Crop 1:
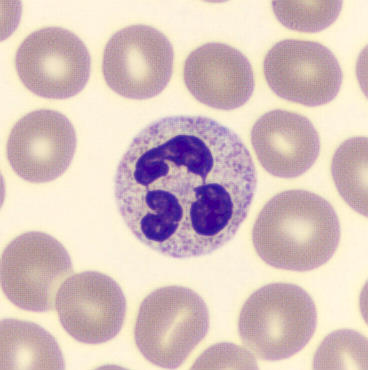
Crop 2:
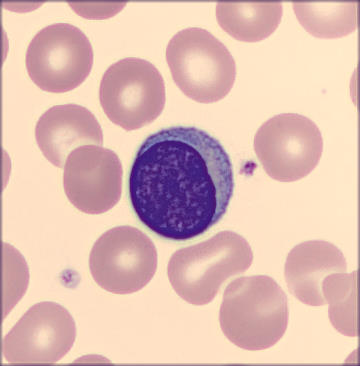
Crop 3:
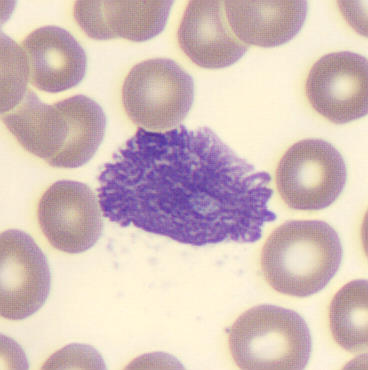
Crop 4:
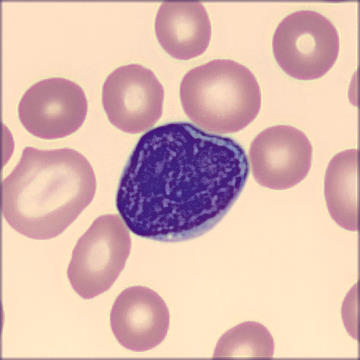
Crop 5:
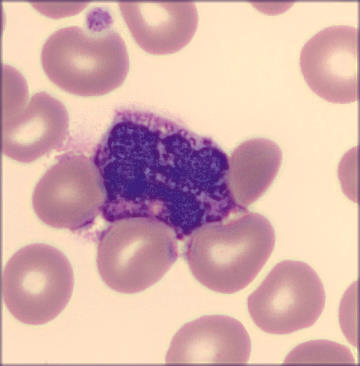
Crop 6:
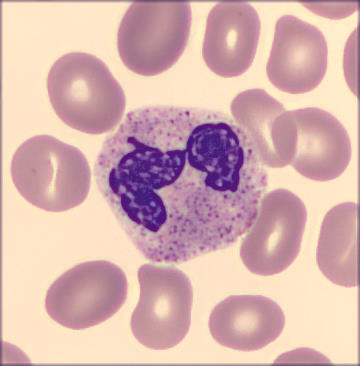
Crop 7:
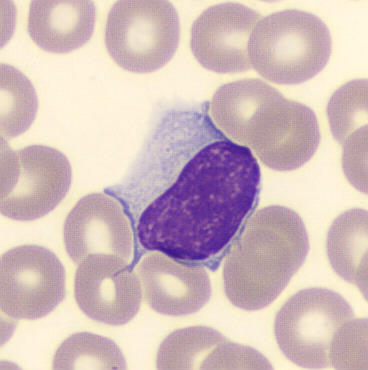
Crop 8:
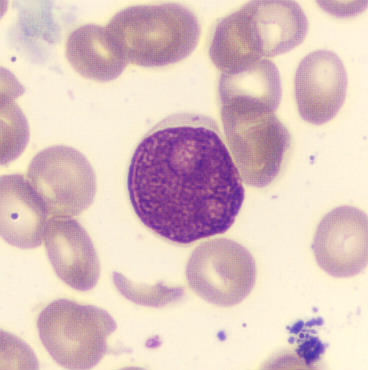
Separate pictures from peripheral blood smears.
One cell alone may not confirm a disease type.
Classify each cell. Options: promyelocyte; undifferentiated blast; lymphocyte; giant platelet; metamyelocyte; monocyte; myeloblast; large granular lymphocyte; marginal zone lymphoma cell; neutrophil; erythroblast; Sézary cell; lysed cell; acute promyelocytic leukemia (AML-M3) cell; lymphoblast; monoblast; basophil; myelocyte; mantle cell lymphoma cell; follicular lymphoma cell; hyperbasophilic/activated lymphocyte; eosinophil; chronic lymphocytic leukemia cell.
Crop 1: neutrophil
Crop 2: lymphocyte
Crop 3: lysed cell
Crop 4: undifferentiated blast
Crop 5: basophil
Crop 6: neutrophil
Crop 7: hyperbasophilic/activated lymphocyte
Crop 8: lymphoblast